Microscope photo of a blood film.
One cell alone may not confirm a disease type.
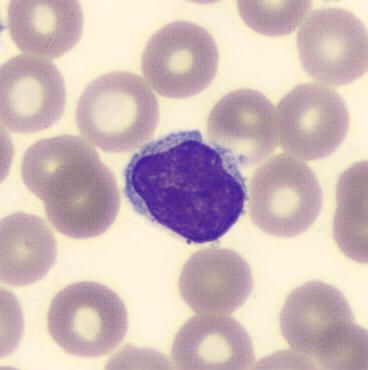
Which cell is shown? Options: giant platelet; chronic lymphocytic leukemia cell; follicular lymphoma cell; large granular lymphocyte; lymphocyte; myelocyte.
Lymphocyte.